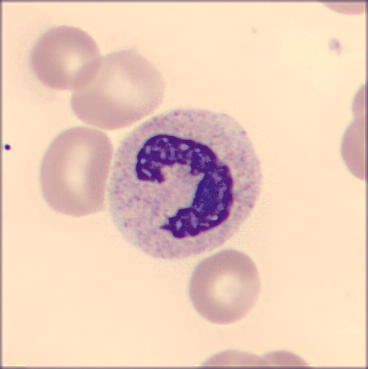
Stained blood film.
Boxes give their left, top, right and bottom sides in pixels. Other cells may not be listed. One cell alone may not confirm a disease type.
left=107, top=105, right=261, bottom=259: neutrophil